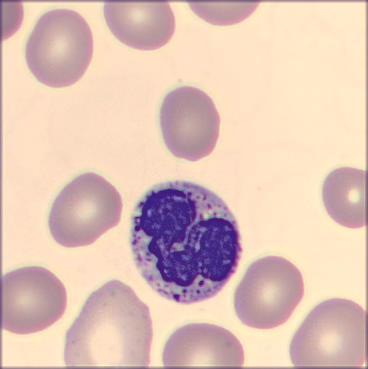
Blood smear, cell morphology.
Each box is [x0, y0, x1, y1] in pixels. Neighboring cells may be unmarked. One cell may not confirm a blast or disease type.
Basophil: [127, 178, 242, 305]